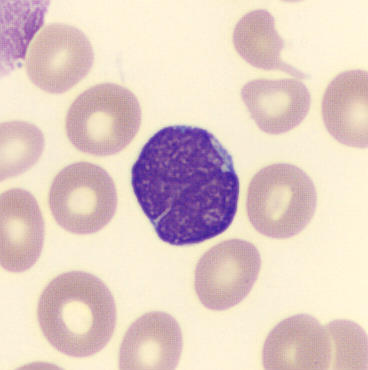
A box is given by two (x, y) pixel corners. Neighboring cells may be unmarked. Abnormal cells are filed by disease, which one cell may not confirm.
Stained blood film.
Mantle cell lymphoma cell: (129, 122)-(242, 248)